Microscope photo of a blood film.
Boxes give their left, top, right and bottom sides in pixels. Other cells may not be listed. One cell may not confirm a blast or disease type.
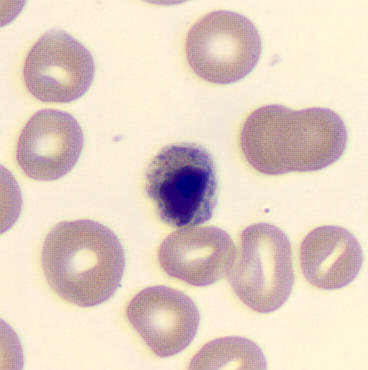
left=142, top=138, right=221, bottom=229: erythroblast